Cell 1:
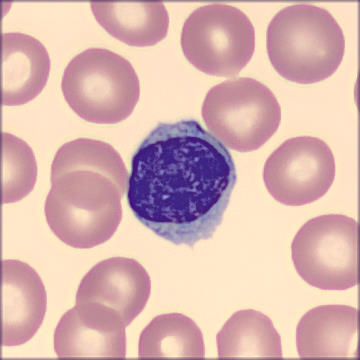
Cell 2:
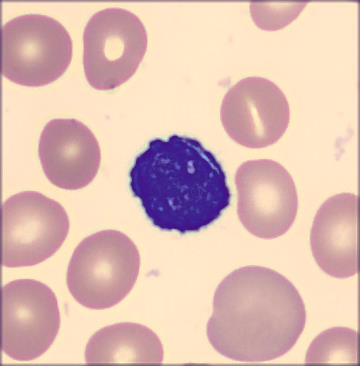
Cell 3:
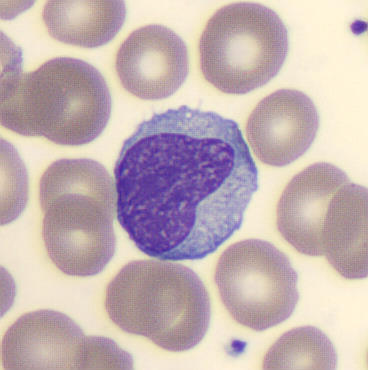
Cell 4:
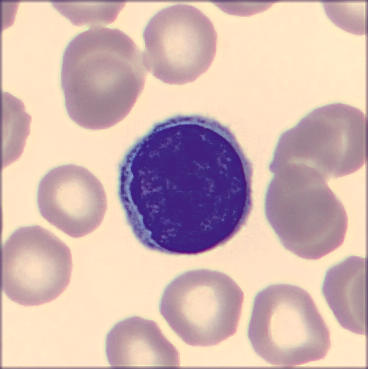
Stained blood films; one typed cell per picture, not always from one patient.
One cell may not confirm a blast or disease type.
Cell 1: chronic lymphocytic leukemia cell
Cell 2: lymphocyte
Cell 3: hyperbasophilic/activated lymphocyte
Cell 4: Sézary cell